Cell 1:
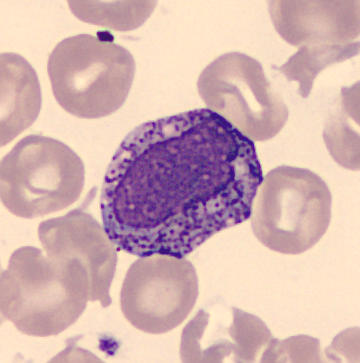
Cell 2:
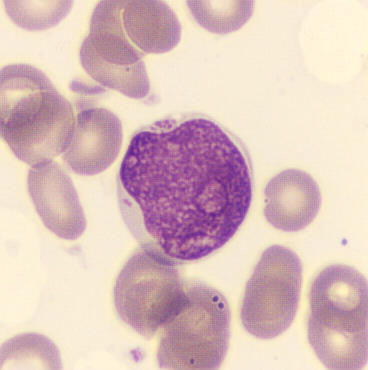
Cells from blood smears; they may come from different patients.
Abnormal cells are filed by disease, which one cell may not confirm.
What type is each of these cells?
Cell 1: promyelocyte
Cell 2: lymphoblast